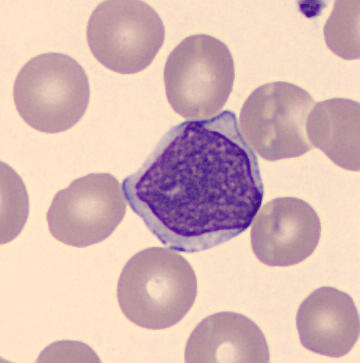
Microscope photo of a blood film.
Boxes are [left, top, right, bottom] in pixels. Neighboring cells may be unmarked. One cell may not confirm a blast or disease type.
[121, 111, 264, 256]: lymphocyte